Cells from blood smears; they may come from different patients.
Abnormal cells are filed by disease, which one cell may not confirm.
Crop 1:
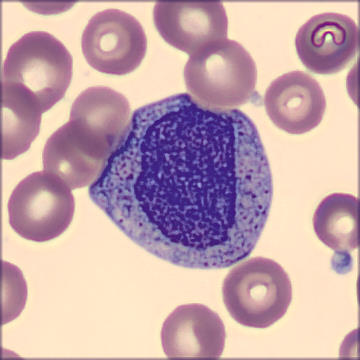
Acute promyelocytic leukemia (AML-M3) cell.
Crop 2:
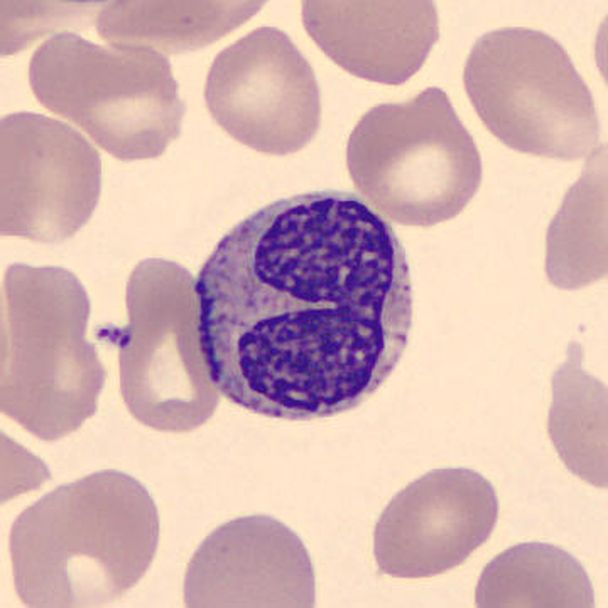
Metamyelocyte.